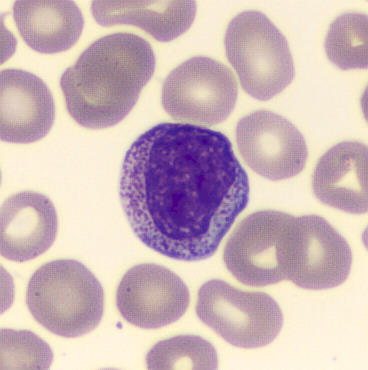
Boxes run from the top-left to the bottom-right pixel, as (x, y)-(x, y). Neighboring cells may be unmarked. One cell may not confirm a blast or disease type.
Microscope photo of a blood film.
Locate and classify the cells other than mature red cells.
Myelocyte: (113, 120)-(251, 262)